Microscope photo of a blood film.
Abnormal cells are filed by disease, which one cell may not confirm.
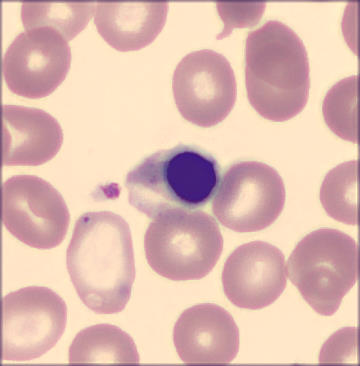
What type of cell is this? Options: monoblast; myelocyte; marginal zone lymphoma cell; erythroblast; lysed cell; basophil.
Erythroblast.